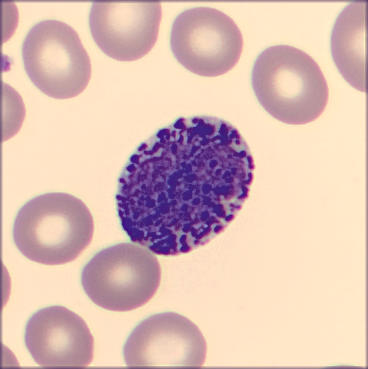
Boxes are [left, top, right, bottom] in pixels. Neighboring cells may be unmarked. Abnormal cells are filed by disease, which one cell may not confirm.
Blood smear, cell morphology.
[113, 114, 255, 259]: basophil